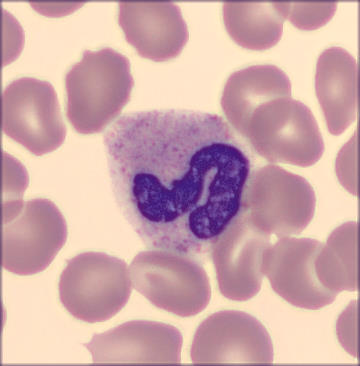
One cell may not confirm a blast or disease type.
Blood smear, cell morphology.
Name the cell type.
The cell is a neutrophil.